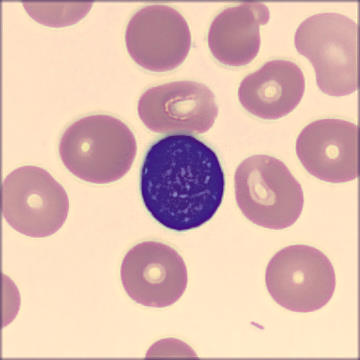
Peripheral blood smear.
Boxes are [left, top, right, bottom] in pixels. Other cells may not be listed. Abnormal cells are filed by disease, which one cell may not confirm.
Lymphoblast: [138, 131, 226, 233]